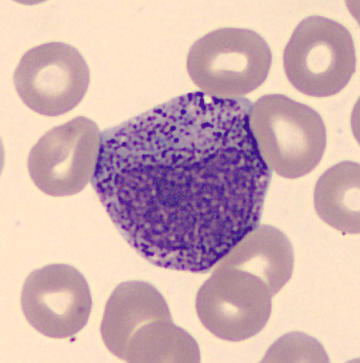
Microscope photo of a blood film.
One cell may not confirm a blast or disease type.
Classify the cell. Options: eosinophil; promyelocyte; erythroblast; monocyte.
Promyelocyte.